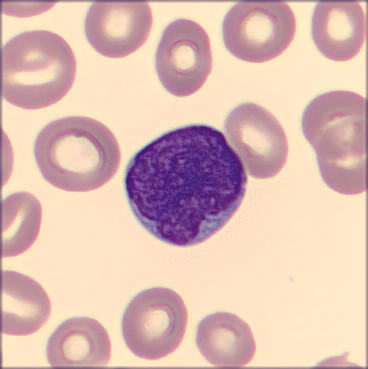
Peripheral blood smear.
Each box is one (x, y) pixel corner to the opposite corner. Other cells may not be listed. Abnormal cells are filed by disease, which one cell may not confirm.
Lymphoblast: (122, 122) to (248, 248)